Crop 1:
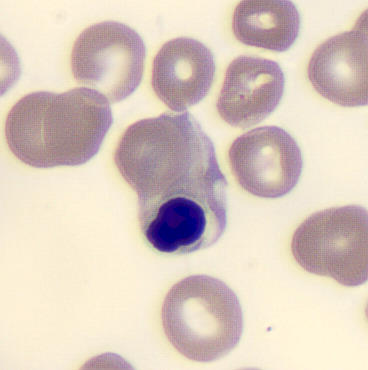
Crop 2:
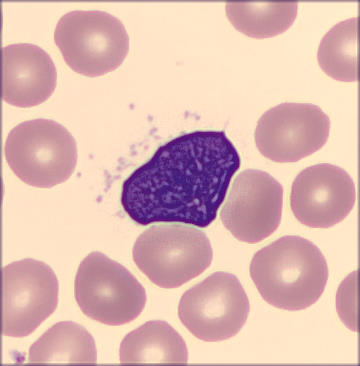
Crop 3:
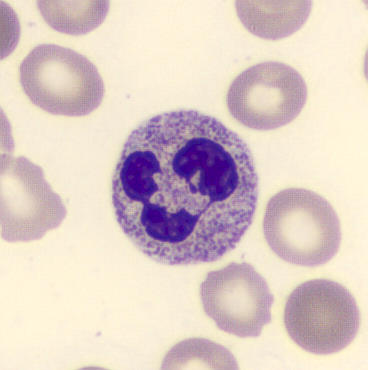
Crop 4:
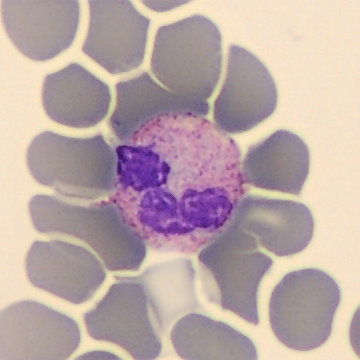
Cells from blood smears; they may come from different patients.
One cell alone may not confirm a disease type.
Crop 1: erythroblast
Crop 2: lysed cell
Crop 3: neutrophil
Crop 4: neutrophil